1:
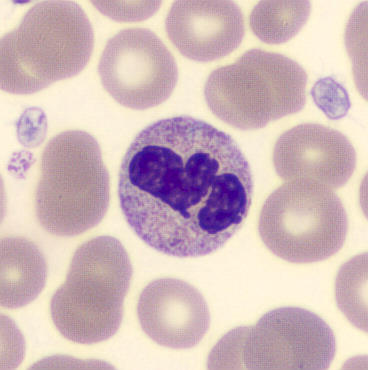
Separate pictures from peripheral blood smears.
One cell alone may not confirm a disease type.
Neutrophil.
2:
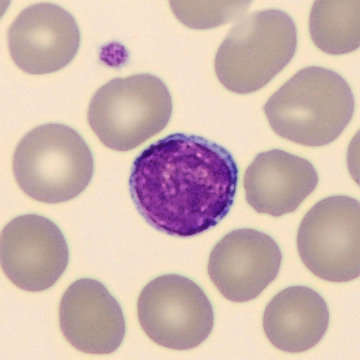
Chronic lymphocytic leukemia cell.